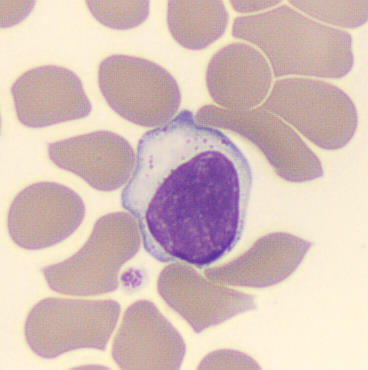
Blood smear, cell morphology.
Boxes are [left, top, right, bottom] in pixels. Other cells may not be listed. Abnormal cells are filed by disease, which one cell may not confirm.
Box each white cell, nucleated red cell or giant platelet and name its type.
Large granular lymphocyte: [122, 106, 256, 271]